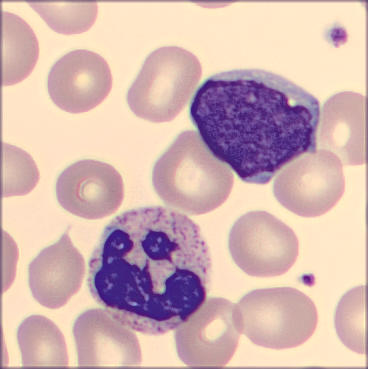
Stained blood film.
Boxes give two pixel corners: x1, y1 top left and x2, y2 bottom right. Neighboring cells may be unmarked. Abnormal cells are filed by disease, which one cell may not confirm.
Neutrophil: x1=69 y1=188 x2=236 y2=333
Chronic lymphocytic leukemia cell: x1=189 y1=63 x2=319 y2=183